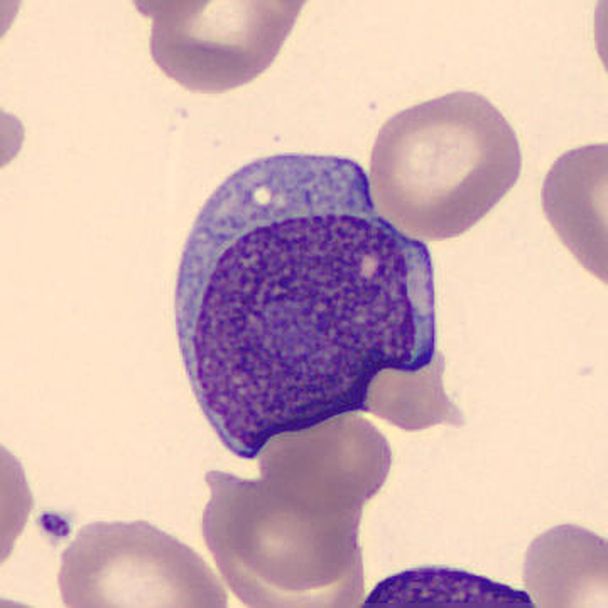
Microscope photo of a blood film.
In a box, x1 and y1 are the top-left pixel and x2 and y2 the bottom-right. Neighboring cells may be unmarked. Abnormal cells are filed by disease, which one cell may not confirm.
Myeloblast: x1=173 y1=151 x2=440 y2=462